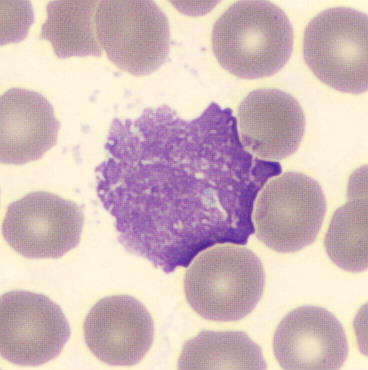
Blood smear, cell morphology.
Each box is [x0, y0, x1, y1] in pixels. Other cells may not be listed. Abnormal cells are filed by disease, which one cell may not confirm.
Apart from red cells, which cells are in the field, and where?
Lysed cell: [90, 101, 281, 274]